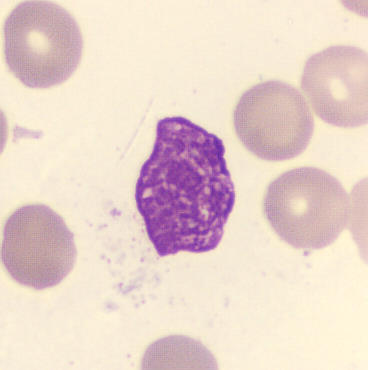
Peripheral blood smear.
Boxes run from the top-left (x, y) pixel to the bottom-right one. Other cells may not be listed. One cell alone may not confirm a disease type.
(132, 114) to (238, 260): lysed cell